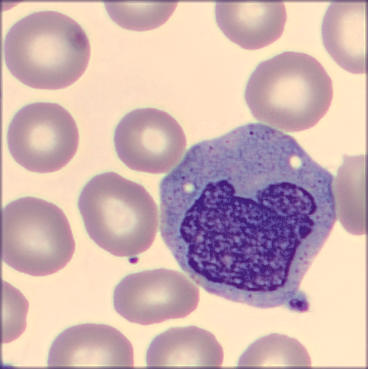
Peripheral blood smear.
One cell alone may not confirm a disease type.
Monocyte.